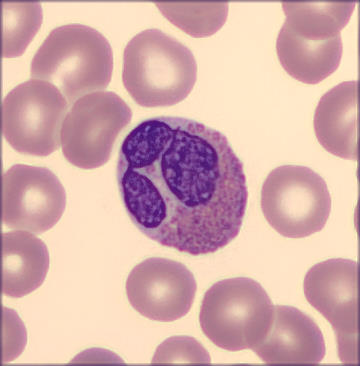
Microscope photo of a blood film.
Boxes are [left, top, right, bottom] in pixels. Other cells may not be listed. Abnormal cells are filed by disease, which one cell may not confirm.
Eosinophil: [114, 114, 250, 258]